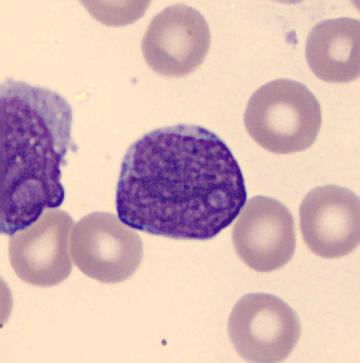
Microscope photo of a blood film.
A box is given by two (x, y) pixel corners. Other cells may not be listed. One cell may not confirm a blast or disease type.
(113, 121)-(248, 243): lymphoblast